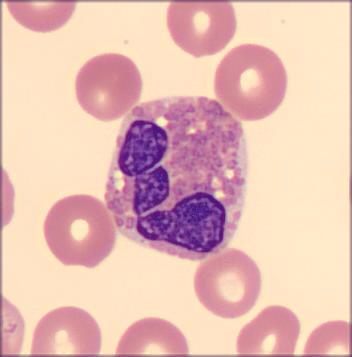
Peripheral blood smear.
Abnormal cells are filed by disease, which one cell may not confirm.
Eosinophil.